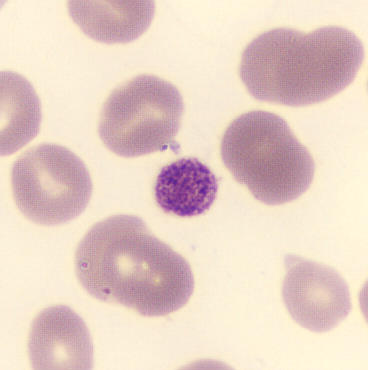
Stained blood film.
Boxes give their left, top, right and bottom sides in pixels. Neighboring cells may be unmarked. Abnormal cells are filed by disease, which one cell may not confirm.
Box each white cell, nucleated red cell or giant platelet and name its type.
Giant platelet: left=138, top=142, right=240, bottom=209